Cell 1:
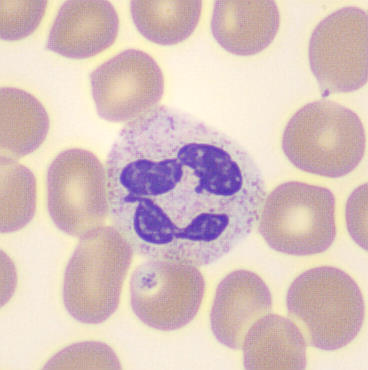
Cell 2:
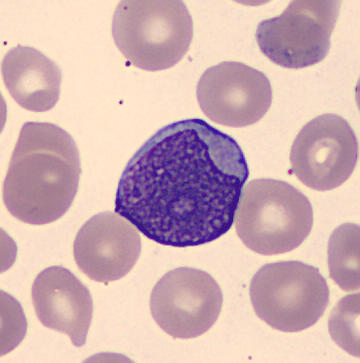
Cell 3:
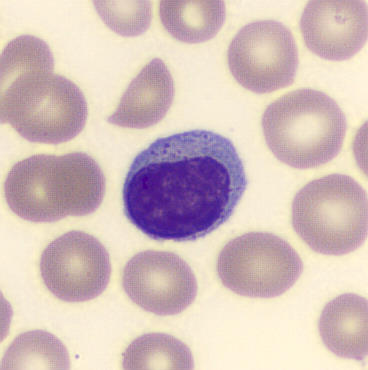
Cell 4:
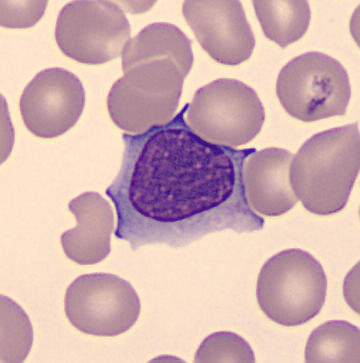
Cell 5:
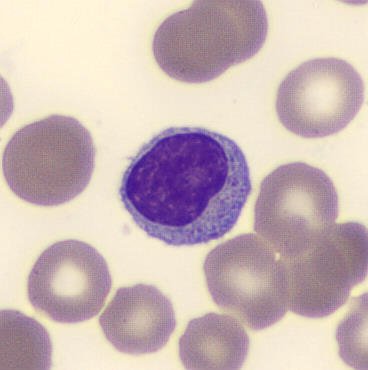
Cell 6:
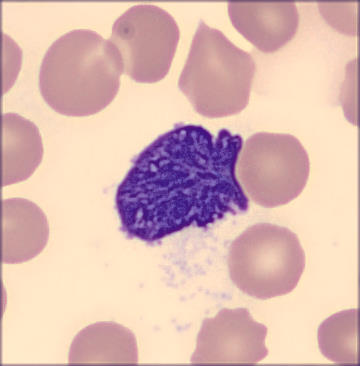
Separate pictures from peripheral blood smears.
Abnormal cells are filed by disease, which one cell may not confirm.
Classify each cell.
Cell 1: neutrophil
Cell 2: myeloblast
Cell 3: lymphocyte
Cell 4: hyperbasophilic/activated lymphocyte
Cell 5: large granular lymphocyte
Cell 6: lysed cell